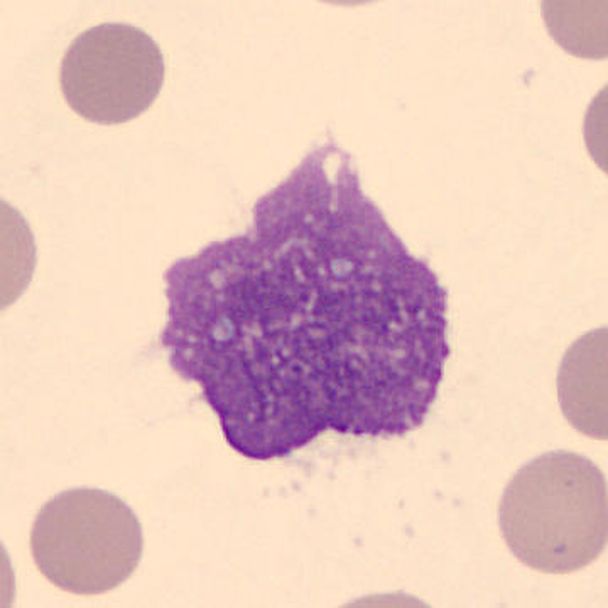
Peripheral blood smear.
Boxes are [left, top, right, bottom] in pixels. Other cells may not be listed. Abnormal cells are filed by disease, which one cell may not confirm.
Lysed cell: [162, 144, 450, 469]